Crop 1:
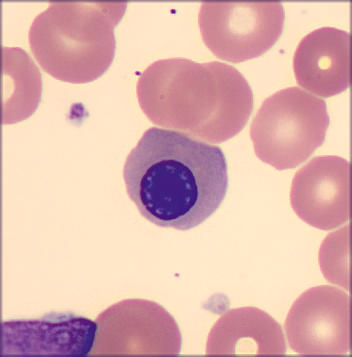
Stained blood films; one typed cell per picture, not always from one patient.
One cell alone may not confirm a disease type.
Erythroblast.
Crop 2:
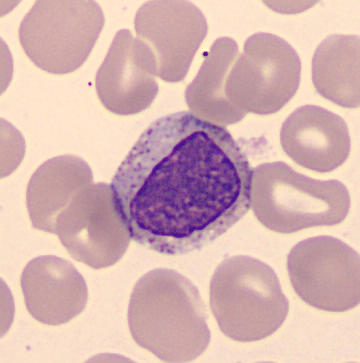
Myelocyte.
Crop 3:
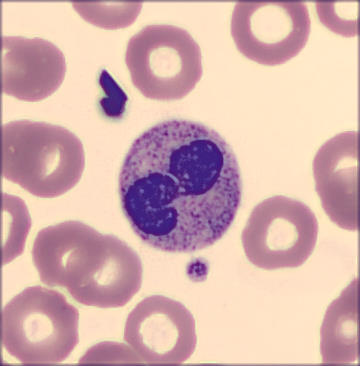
Neutrophil.